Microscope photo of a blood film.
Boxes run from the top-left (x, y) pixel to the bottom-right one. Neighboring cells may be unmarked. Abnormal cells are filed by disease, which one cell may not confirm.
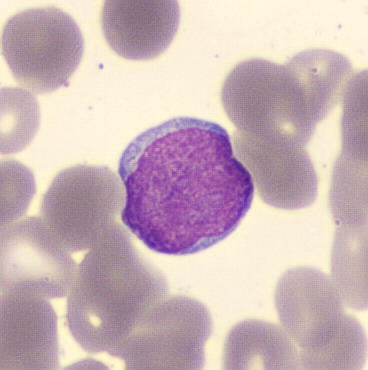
Undifferentiated blast: (117, 115) to (255, 258)